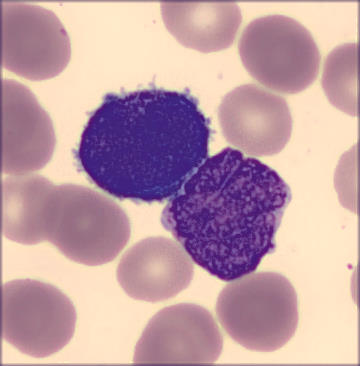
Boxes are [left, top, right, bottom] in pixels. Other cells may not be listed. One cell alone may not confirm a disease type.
Peripheral blood smear.
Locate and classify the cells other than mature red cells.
Acute promyelocytic leukemia (AML-M3) cell: [76, 85, 211, 204]
Acute promyelocytic leukemia (AML-M3) cell: [163, 147, 291, 282]